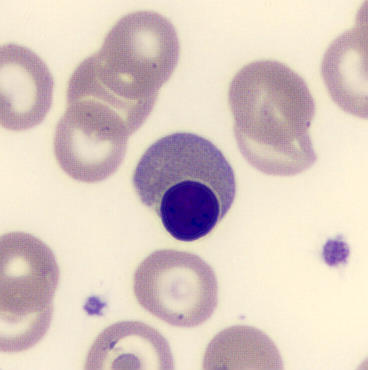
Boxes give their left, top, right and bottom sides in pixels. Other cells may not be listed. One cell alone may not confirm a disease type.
Microscope photo of a blood film.
Erythroblast: left=132, top=128, right=239, bottom=241